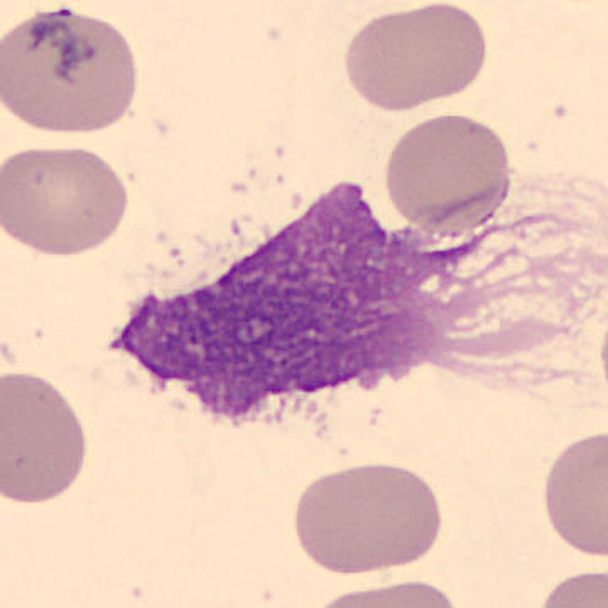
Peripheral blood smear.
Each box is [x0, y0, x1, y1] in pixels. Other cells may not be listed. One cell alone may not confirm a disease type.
Lysed cell: [116, 185, 444, 429]